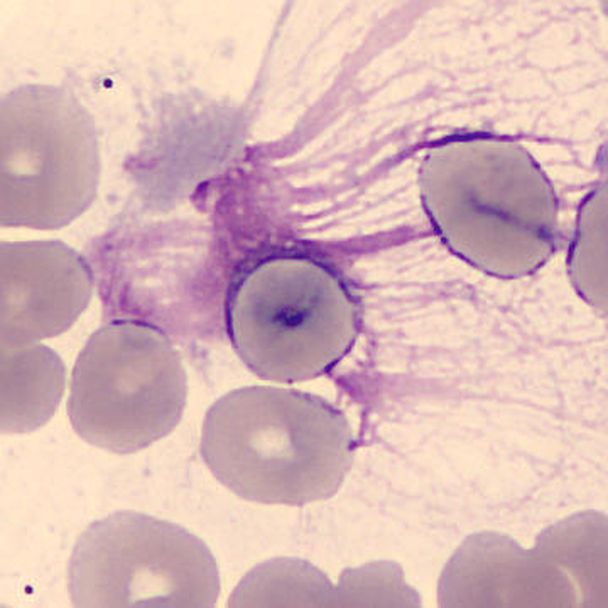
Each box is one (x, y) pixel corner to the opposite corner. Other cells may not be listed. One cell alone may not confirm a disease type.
Blood smear, cell morphology.
Lysed cell: (81, 129) to (449, 453)